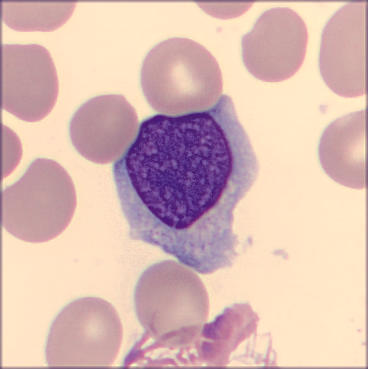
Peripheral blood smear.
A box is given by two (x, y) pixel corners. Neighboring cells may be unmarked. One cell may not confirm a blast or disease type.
(111, 98)-(257, 277): hyperbasophilic/activated lymphocyte